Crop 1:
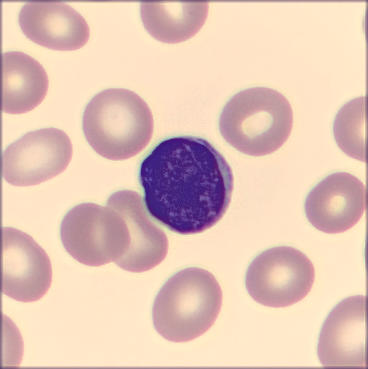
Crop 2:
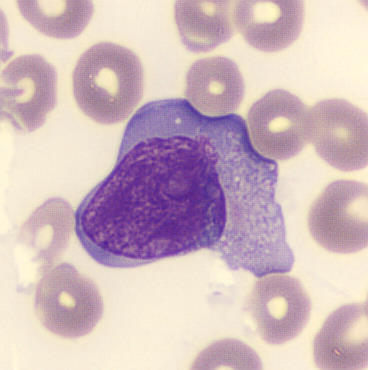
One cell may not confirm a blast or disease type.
Separate pictures from peripheral blood smears.
Crop 1: chronic lymphocytic leukemia cell
Crop 2: hyperbasophilic/activated lymphocyte